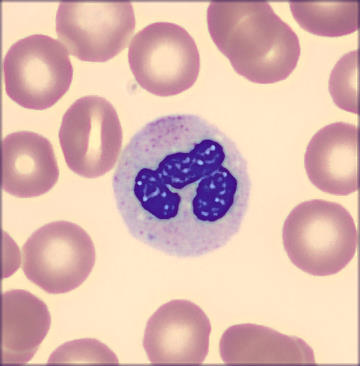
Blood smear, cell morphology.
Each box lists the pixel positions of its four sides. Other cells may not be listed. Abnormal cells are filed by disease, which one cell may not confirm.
left=111, top=113, right=253, bottom=261: neutrophil